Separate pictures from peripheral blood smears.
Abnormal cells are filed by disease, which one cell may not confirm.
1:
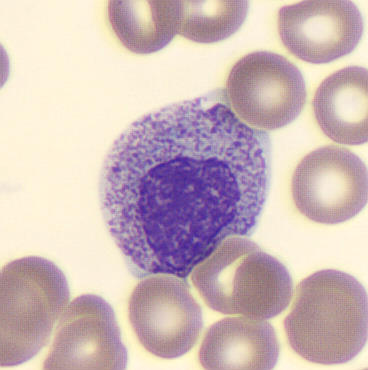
Myelocyte.
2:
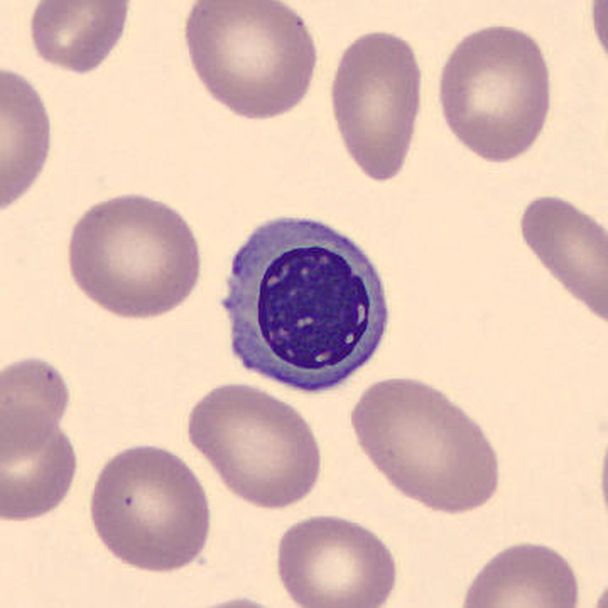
Erythroblast.